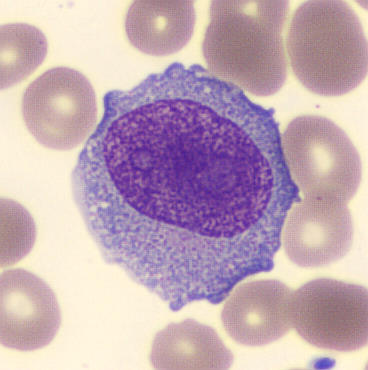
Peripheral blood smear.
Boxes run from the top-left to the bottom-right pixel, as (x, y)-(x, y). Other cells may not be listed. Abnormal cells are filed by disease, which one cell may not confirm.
Monoblast: (74, 60)-(297, 311)